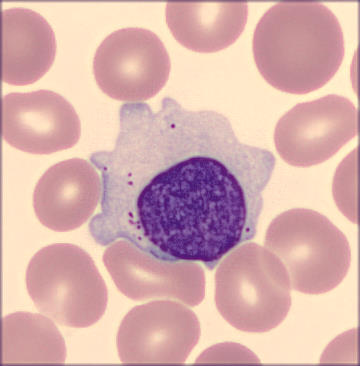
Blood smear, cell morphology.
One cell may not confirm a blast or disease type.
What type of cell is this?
The cell is a large granular lymphocyte.